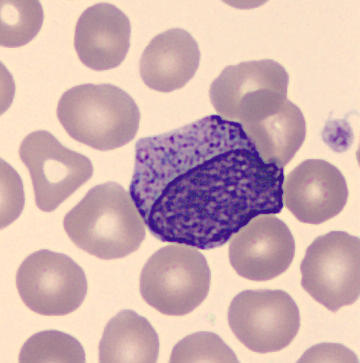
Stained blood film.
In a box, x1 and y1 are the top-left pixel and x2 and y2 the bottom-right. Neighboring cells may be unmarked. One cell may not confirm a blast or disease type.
Myelocyte: x1=126 y1=114 x2=284 y2=253